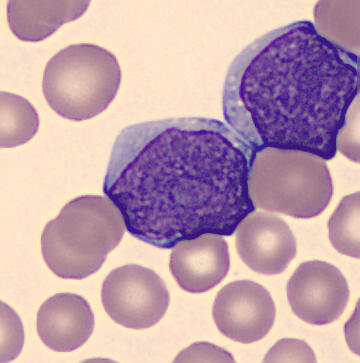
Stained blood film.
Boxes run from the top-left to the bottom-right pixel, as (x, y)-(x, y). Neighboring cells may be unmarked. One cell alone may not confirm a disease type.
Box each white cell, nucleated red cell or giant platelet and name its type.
Lymphoblast: (101, 113)-(255, 251)
Lymphoblast: (220, 17)-(359, 162)